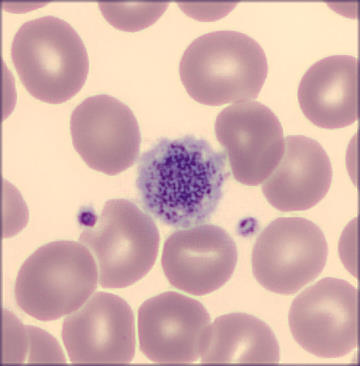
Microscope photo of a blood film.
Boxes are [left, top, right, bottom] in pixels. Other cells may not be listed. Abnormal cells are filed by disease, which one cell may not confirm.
Giant platelet: [137, 134, 227, 228]